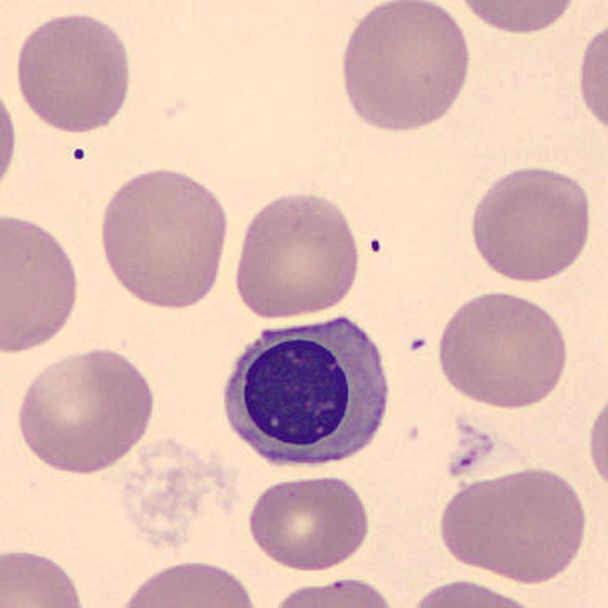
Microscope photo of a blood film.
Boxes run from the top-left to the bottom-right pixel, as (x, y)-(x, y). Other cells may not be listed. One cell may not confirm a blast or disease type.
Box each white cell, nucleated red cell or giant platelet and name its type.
Erythroblast: (229, 311)-(392, 465)